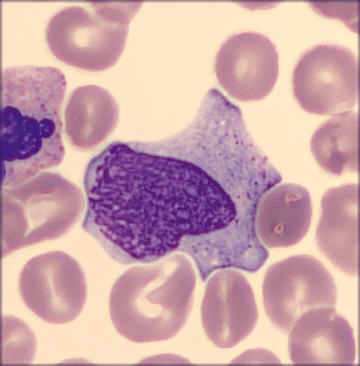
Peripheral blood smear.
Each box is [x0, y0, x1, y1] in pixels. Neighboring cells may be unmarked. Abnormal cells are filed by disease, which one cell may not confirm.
Neutrophil: [0, 65, 66, 189]
Monocyte: [82, 93, 277, 282]